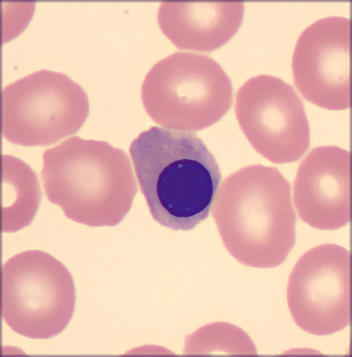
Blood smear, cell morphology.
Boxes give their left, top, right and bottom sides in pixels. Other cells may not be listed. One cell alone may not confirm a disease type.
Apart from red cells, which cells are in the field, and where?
Erythroblast: left=130, top=126, right=221, bottom=231